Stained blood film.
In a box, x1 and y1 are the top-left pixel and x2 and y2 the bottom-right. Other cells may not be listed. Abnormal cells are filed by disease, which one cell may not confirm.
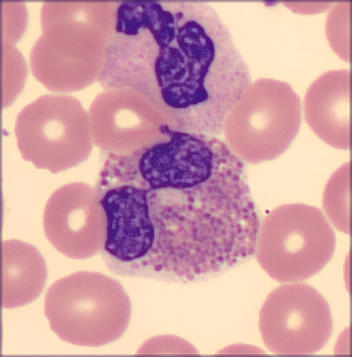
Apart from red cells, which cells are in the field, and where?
Eosinophil: x1=95 y1=130 x2=260 y2=286
Eosinophil: x1=98 y1=0 x2=250 y2=135